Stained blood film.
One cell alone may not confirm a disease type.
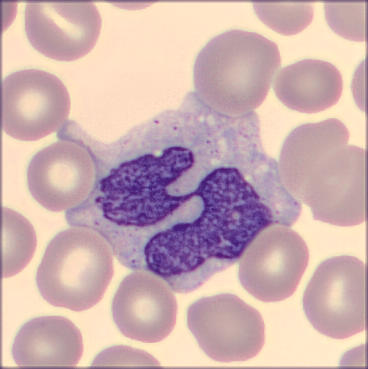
Cell type: monocyte.